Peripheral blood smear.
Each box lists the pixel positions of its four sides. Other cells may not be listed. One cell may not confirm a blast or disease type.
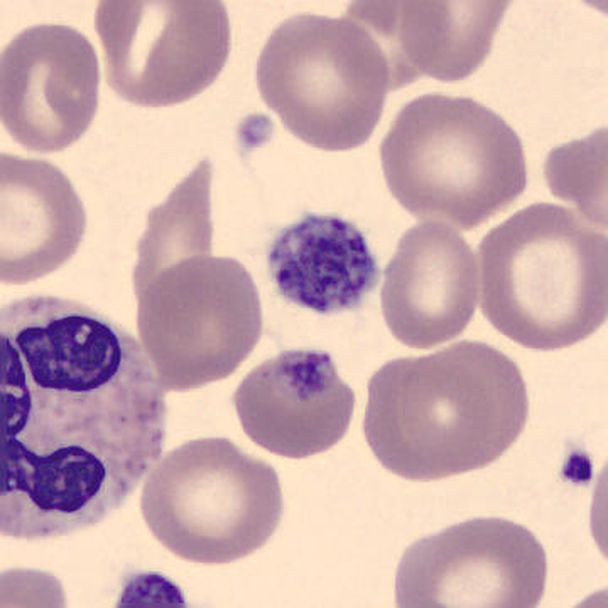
Neutrophil: left=0, top=305, right=167, bottom=554